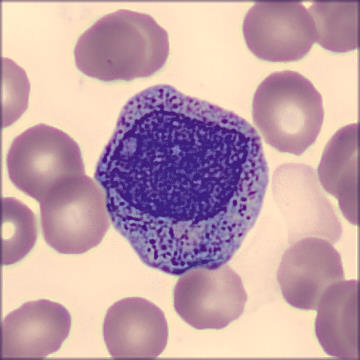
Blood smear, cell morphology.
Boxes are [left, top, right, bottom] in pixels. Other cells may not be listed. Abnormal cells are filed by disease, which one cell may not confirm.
Acute promyelocytic leukemia (AML-M3) cell: [93, 82, 270, 278]